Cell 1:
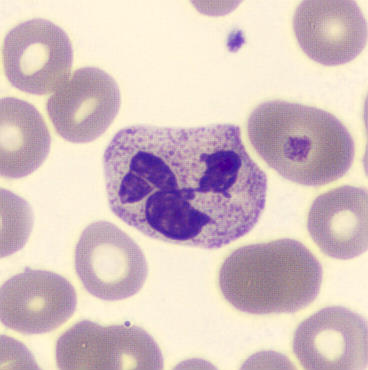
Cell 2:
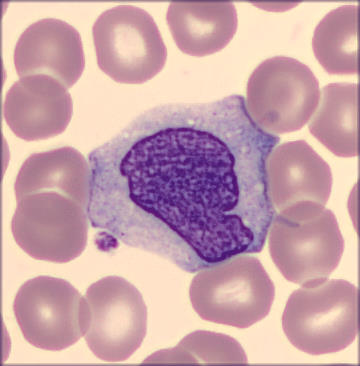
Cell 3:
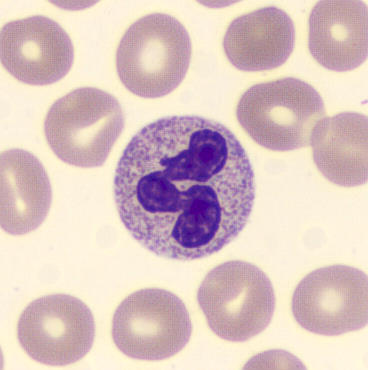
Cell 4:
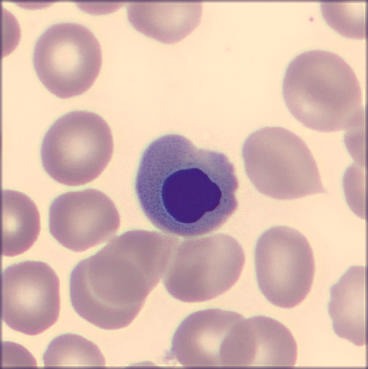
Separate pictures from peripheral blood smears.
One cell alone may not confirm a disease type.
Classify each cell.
Cell 1: neutrophil
Cell 2: monocyte
Cell 3: neutrophil
Cell 4: erythroblast